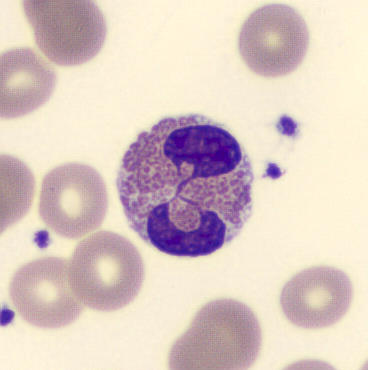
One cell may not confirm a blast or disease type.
Stained blood film.
Cell type: eosinophil.